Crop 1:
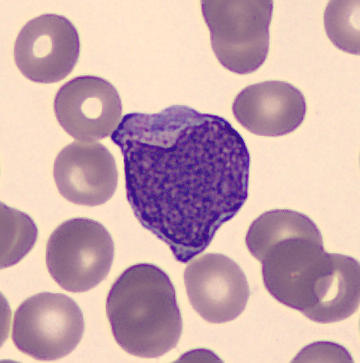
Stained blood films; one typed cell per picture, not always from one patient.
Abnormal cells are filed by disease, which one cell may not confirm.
Acute promyelocytic leukemia (AML-M3) cell.
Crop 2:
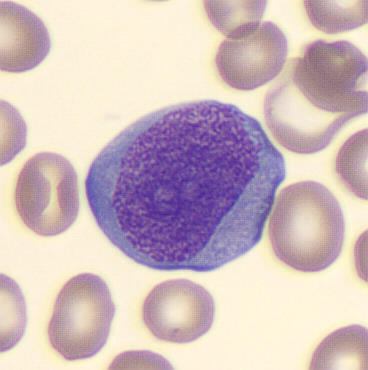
Myeloblast.
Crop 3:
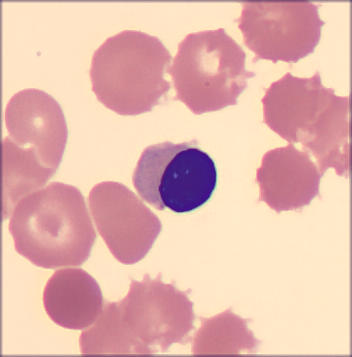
Erythroblast.